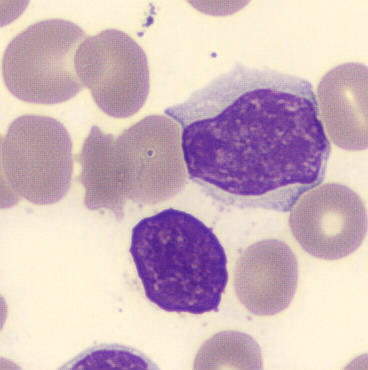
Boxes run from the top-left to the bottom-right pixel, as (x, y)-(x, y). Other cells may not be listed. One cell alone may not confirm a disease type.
Microscope photo of a blood film.
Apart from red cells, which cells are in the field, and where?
Lysed cell: (126, 206)-(229, 317)
Hyperbasophilic/activated lymphocyte: (148, 53)-(344, 215)